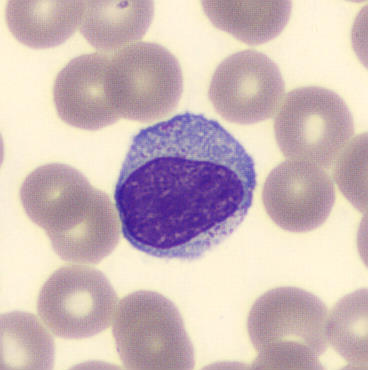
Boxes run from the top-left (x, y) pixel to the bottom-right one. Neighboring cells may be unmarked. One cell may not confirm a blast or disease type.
Peripheral blood smear.
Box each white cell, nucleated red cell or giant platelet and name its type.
Hyperbasophilic/activated lymphocyte: (112, 110) to (259, 263)